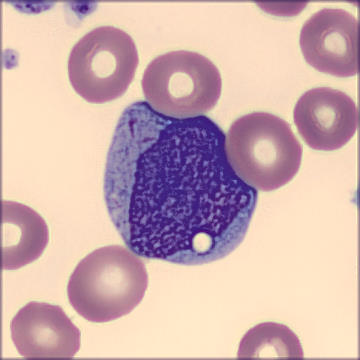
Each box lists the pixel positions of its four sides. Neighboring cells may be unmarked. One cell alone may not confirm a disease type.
Peripheral blood smear.
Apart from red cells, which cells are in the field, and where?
Myeloblast: left=1, top=1, right=76, bottom=14
Myeloblast: left=99, top=99, right=258, bottom=267